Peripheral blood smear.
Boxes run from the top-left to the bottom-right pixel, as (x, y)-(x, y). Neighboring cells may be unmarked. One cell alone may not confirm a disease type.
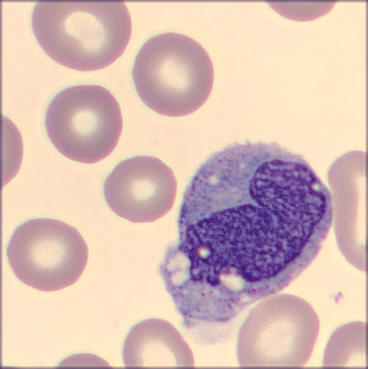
Monocyte: (159, 138)-(330, 337)